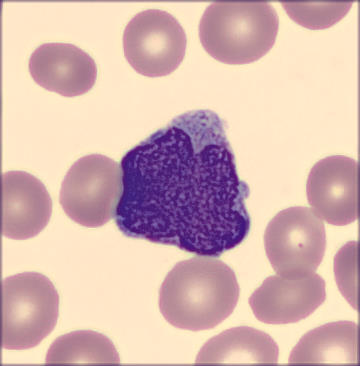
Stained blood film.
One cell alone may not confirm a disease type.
Acute promyelocytic leukemia (AML-M3) cell.